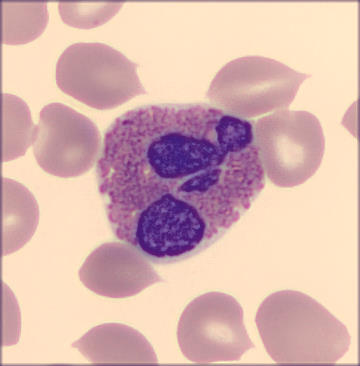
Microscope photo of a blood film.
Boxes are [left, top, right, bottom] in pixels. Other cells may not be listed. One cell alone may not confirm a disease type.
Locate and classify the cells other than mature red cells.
Eosinophil: [96, 99, 266, 264]